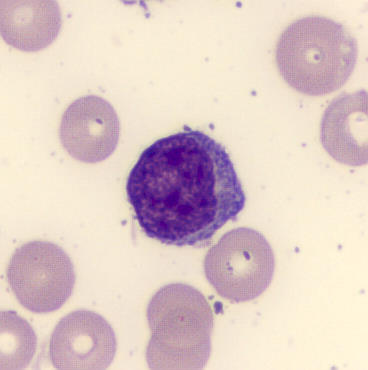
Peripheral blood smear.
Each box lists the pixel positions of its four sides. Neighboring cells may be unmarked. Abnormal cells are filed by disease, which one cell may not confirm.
Lymphoblast: left=124, top=126, right=247, bottom=250